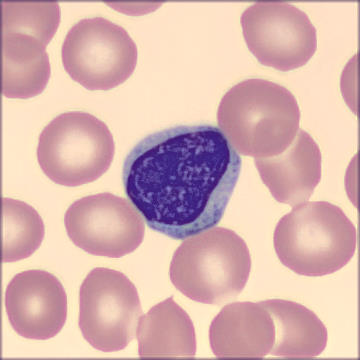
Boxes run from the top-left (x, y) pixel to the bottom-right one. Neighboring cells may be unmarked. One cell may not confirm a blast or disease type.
Microscope photo of a blood film.
(122, 121) to (242, 240): chronic lymphocytic leukemia cell